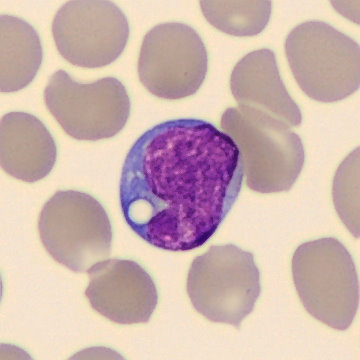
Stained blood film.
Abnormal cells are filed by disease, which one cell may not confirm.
Cell type: chronic lymphocytic leukemia cell.